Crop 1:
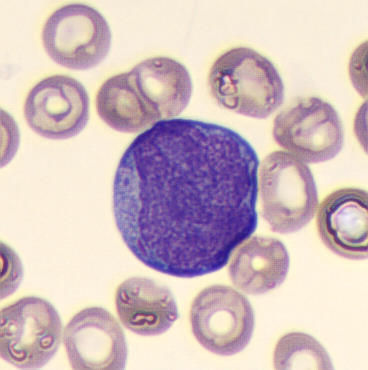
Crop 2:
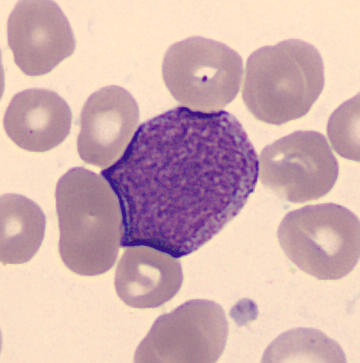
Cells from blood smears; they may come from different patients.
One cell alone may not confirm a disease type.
Crop 1: acute promyelocytic leukemia (AML-M3) cell
Crop 2: myeloblast